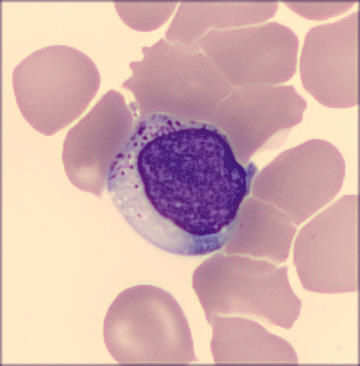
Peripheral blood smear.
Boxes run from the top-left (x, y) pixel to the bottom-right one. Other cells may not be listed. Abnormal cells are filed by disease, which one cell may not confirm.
(105, 112) to (250, 258): large granular lymphocyte